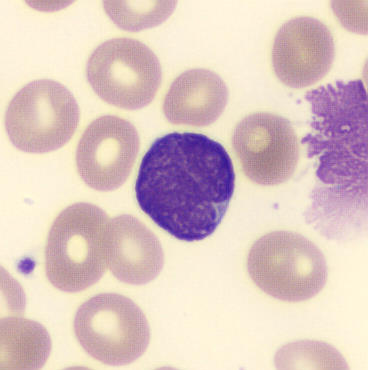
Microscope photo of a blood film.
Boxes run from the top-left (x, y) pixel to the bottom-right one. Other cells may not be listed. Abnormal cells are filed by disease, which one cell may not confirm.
(133, 128) to (238, 242): mantle cell lymphoma cell
(287, 51) to (368, 258): lysed cell